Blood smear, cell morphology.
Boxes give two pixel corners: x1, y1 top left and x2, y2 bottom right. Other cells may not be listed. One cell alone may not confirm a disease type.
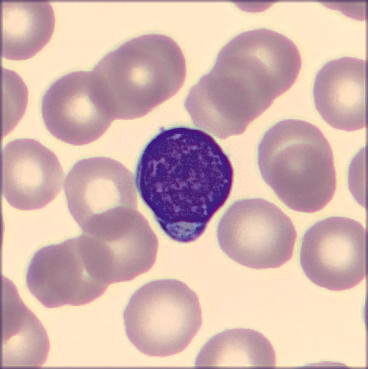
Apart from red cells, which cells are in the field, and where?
Lymphoblast: x1=133 y1=124 x2=234 y2=241